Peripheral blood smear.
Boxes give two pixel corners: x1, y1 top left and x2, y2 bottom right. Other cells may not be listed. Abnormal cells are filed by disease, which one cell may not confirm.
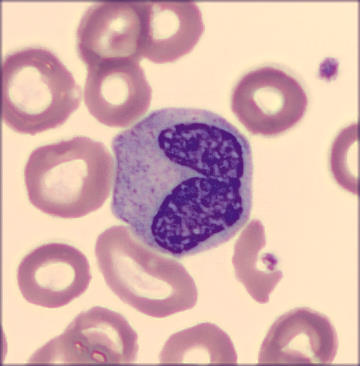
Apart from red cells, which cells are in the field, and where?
Monocyte: x1=109 y1=104 x2=254 y2=257